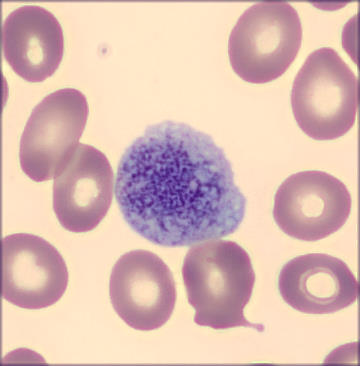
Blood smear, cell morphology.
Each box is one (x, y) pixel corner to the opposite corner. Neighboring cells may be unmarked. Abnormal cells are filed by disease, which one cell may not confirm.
Giant platelet: (111, 119) to (245, 249)